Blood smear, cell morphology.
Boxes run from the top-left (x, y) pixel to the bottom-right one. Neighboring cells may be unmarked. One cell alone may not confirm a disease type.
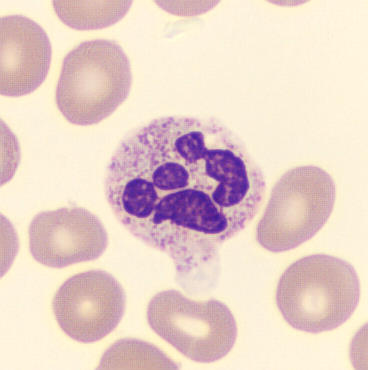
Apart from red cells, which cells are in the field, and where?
Neutrophil: (104, 110) to (265, 289)